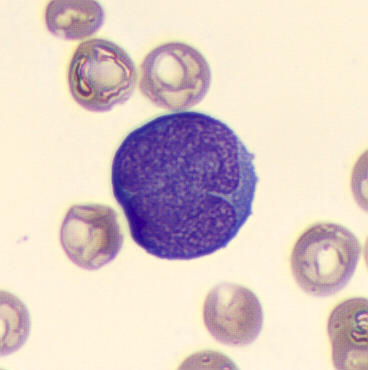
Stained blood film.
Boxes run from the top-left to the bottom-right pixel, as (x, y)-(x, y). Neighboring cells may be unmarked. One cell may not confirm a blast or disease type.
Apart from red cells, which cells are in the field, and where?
Acute promyelocytic leukemia (AML-M3) cell: (109, 109)-(263, 264)